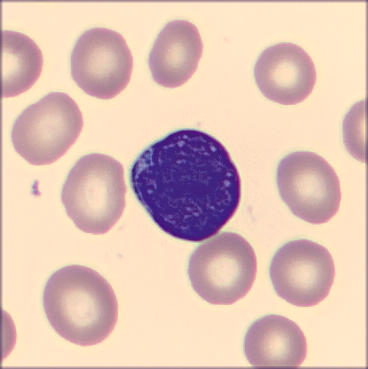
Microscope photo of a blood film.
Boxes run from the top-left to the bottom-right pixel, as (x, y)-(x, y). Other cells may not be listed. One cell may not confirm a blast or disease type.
Lymphoblast: (128, 126)-(241, 241)